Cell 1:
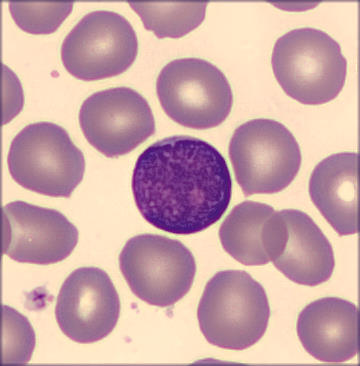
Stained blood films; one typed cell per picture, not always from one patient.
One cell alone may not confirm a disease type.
Follicular lymphoma cell.
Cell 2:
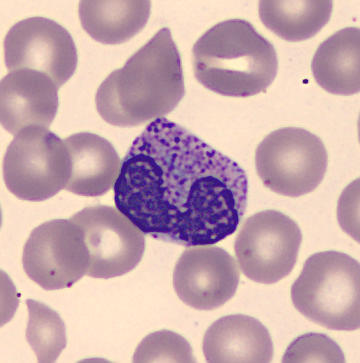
Metamyelocyte.
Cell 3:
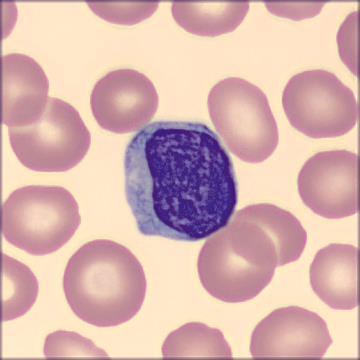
Chronic lymphocytic leukemia cell.
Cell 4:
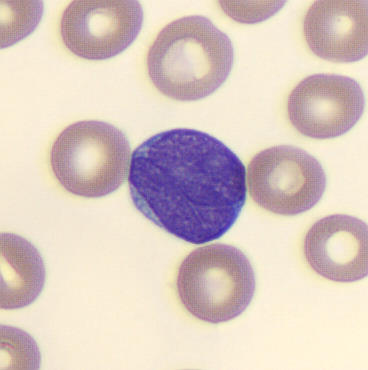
Undifferentiated blast.
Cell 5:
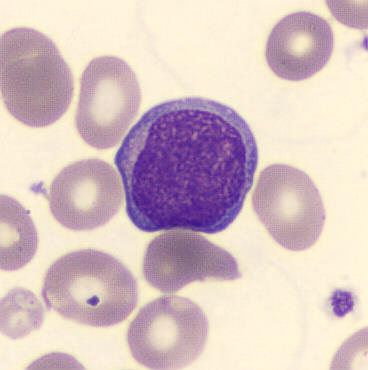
Myeloblast.
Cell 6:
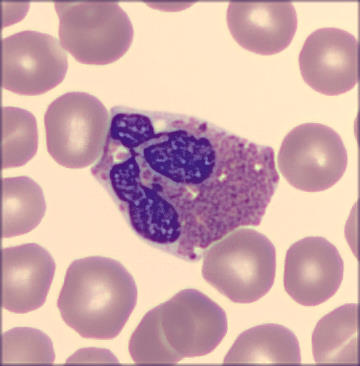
Eosinophil.